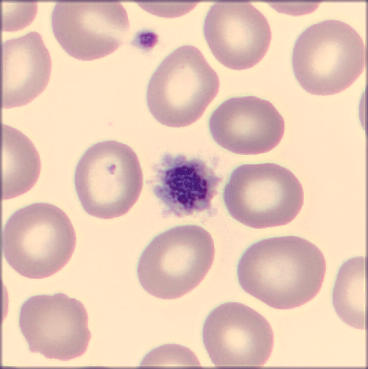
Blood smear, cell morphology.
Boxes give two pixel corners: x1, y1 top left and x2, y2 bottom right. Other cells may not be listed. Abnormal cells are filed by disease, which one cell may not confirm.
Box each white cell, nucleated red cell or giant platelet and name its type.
Giant platelet: x1=150 y1=153 x2=217 y2=220